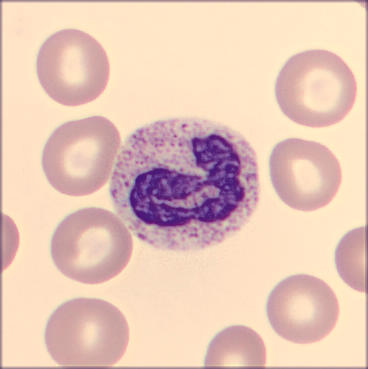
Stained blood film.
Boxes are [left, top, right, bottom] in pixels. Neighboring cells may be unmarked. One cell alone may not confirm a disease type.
Neutrophil: [109, 115, 261, 255]